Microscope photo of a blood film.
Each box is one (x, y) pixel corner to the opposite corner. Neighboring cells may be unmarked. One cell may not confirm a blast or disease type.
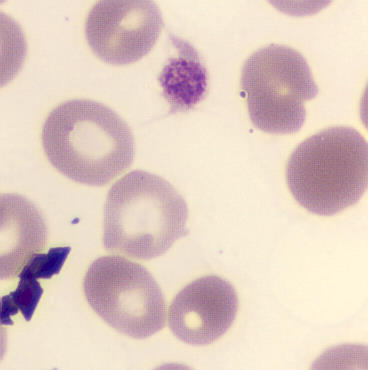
(137, 31) to (219, 125): giant platelet